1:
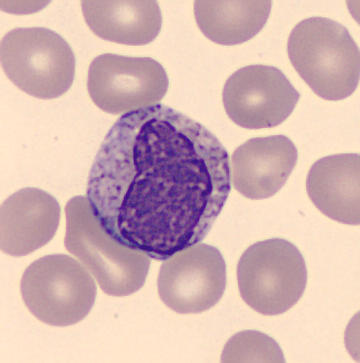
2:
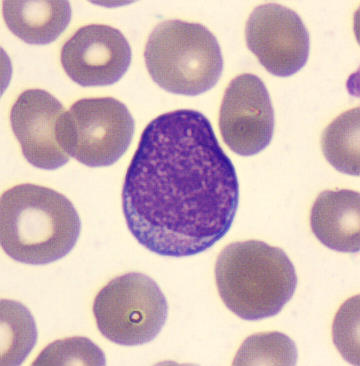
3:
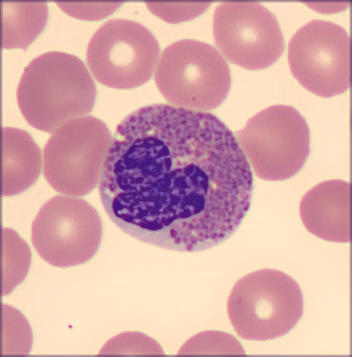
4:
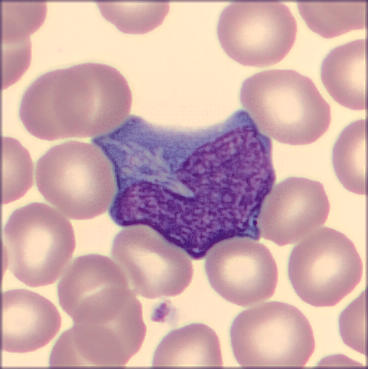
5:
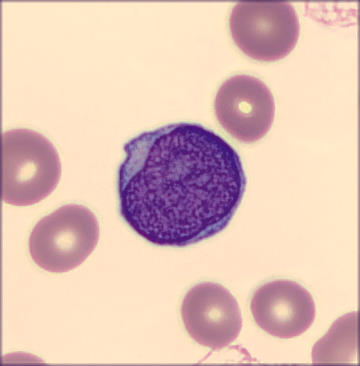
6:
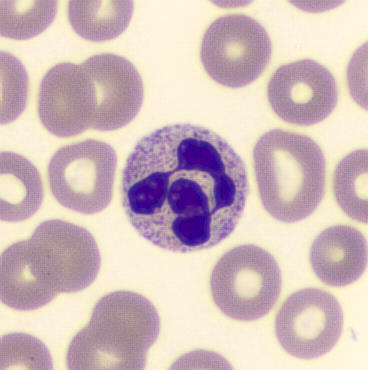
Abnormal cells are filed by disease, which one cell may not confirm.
Separate pictures from peripheral blood smears.
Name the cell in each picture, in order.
1: myelocyte
2: lymphocyte
3: eosinophil
4: hyperbasophilic/activated lymphocyte
5: lymphoblast
6: neutrophil